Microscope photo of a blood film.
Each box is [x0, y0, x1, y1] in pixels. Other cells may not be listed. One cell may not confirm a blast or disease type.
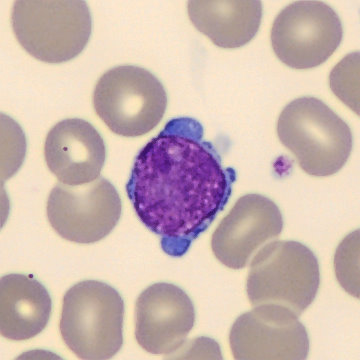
[123, 114, 238, 260]: lymphocyte